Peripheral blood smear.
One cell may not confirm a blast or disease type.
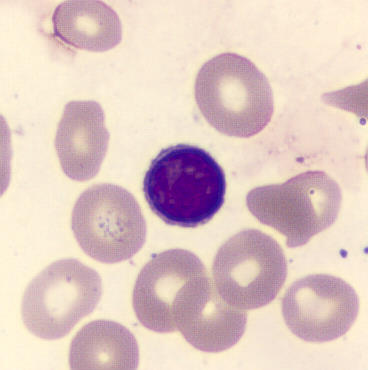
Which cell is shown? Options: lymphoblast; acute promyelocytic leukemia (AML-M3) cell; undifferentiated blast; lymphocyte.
The cell is a lymphocyte.